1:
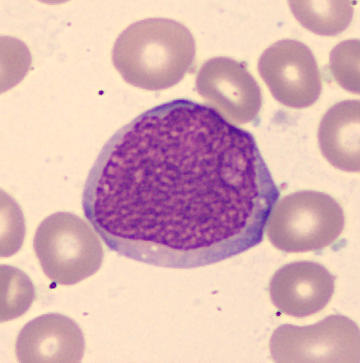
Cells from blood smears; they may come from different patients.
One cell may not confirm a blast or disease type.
Myeloblast.
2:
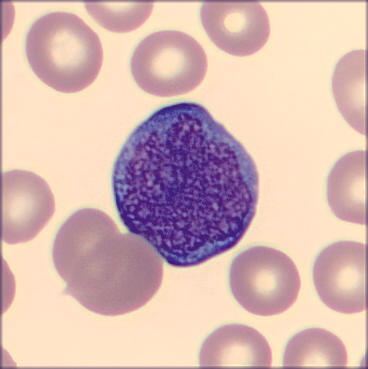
Myeloblast.
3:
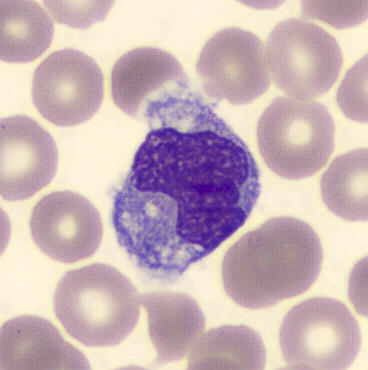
Monocyte.